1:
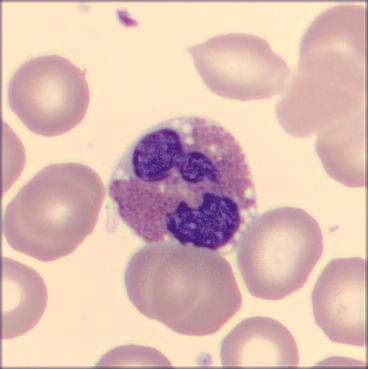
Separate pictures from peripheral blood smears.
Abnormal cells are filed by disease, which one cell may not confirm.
Eosinophil.
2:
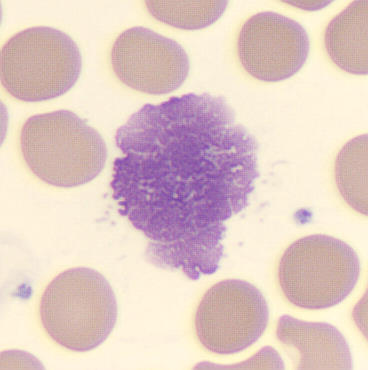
Lysed cell.